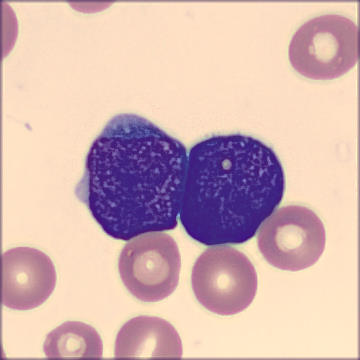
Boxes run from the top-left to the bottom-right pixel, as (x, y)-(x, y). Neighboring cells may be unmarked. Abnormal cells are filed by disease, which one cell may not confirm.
Stained blood film.
Lymphoblast: (75, 112)-(187, 240)
Lymphoblast: (175, 130)-(286, 246)